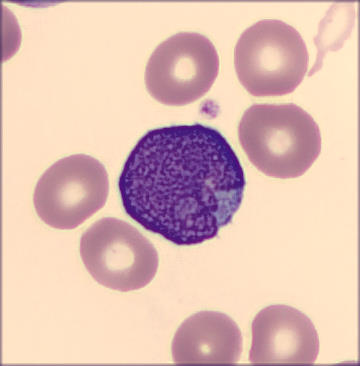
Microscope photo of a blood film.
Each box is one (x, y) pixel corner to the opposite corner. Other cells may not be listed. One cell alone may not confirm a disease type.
Lymphoblast: (117, 121) to (247, 247)